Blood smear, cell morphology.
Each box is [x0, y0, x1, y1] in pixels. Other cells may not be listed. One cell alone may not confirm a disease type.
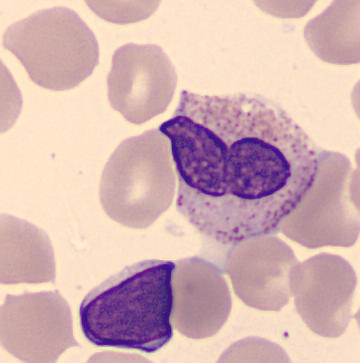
Lymphocyte: [56, 258, 203, 360]
Metamyelocyte: [160, 89, 319, 246]